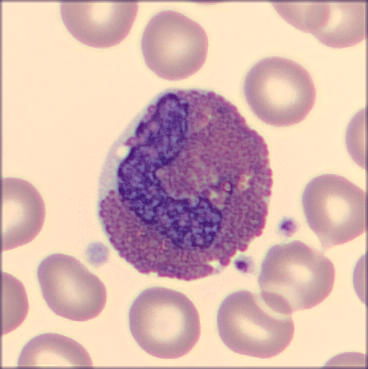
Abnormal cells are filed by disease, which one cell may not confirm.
Microscope photo of a blood film.
This is an eosinophil.